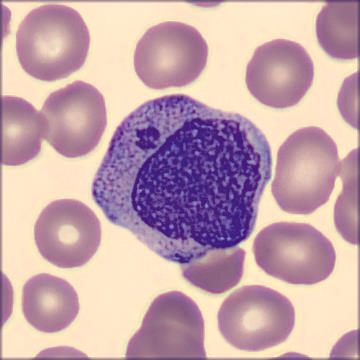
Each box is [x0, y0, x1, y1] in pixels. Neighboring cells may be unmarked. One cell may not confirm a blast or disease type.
Peripheral blood smear.
Acute promyelocytic leukemia (AML-M3) cell: [91, 93, 273, 267]